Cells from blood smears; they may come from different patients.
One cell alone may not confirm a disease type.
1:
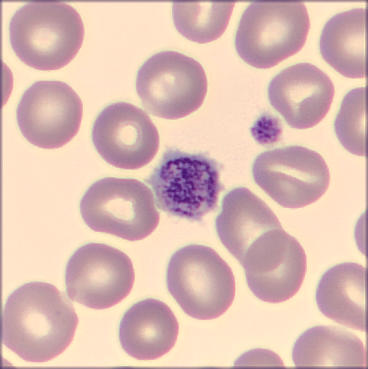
Giant platelet.
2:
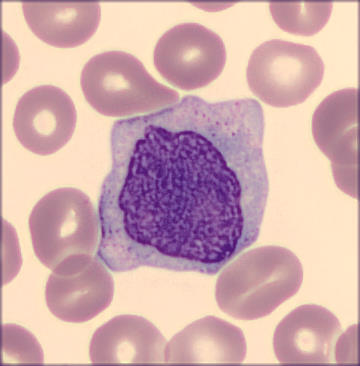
Monocyte.
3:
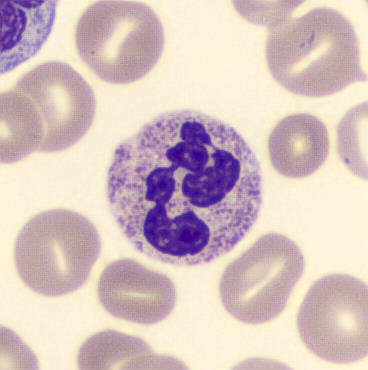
Neutrophil.
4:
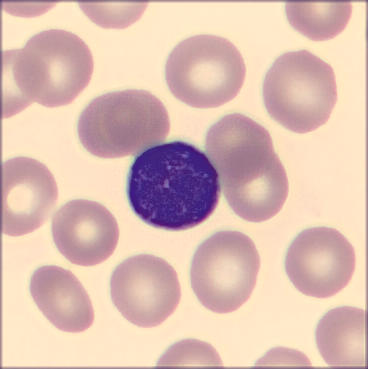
Chronic lymphocytic leukemia cell.